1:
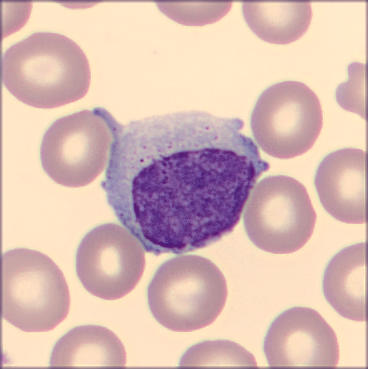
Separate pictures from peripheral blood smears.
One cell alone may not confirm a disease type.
Large granular lymphocyte.
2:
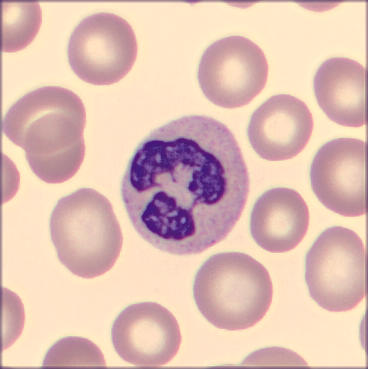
Neutrophil.
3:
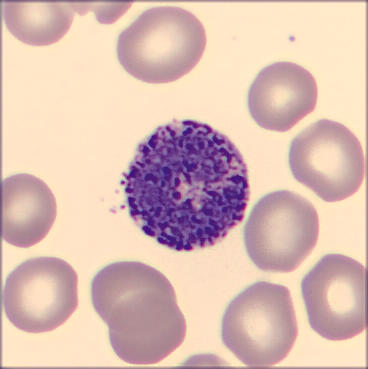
Basophil.
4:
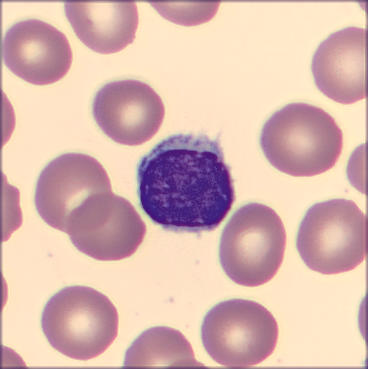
Lymphocyte.